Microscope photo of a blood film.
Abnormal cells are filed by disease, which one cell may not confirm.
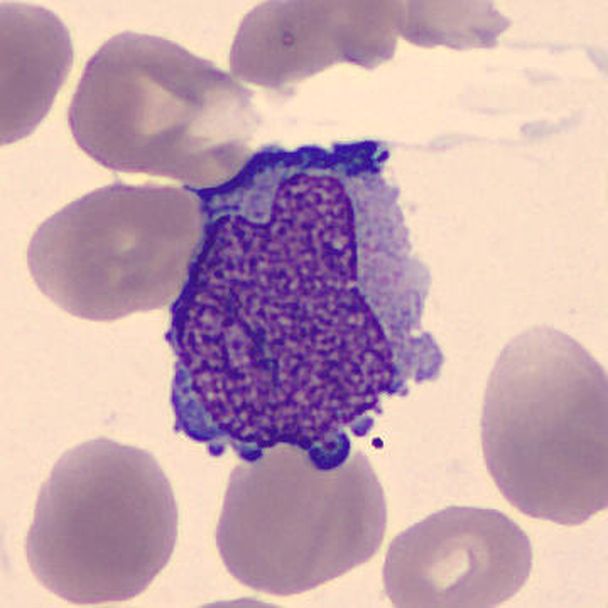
Myeloblast.